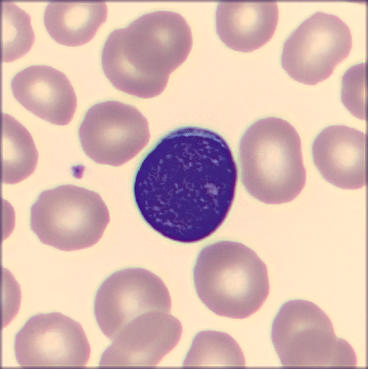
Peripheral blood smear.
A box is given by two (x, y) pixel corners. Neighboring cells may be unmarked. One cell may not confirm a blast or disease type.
Lymphoblast: (131, 123)-(238, 244)